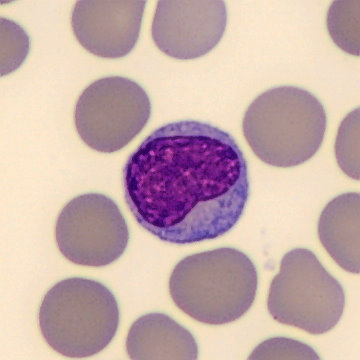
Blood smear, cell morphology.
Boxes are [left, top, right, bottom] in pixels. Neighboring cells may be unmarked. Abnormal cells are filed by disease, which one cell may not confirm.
[121, 115, 254, 248]: lymphocyte